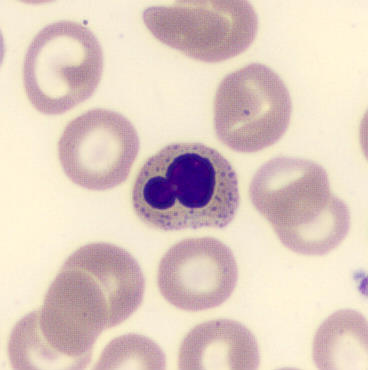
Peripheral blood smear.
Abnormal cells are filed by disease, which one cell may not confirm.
Classified as an erythroblast.